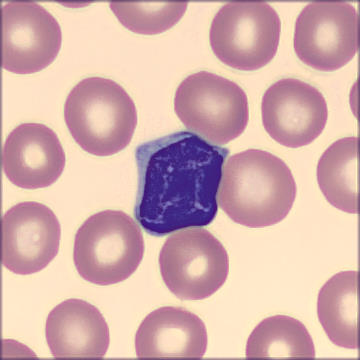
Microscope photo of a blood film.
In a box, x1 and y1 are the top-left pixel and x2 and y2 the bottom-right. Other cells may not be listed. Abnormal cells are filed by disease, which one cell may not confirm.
x1=131 y1=129 x2=229 y2=236: chronic lymphocytic leukemia cell